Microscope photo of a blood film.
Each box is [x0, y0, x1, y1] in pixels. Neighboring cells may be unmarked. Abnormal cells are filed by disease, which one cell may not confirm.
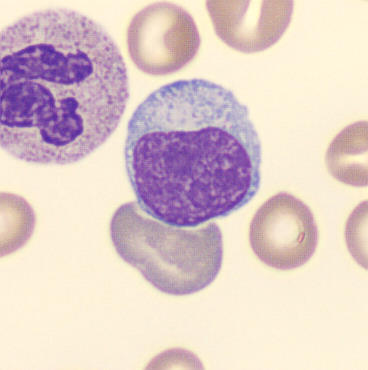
[120, 76, 266, 233]: hyperbasophilic/activated lymphocyte